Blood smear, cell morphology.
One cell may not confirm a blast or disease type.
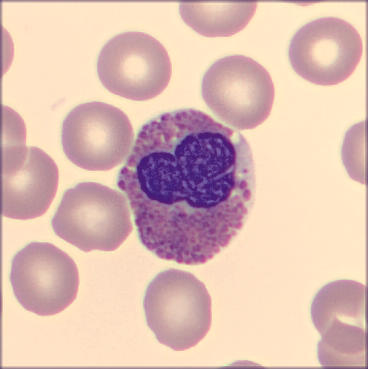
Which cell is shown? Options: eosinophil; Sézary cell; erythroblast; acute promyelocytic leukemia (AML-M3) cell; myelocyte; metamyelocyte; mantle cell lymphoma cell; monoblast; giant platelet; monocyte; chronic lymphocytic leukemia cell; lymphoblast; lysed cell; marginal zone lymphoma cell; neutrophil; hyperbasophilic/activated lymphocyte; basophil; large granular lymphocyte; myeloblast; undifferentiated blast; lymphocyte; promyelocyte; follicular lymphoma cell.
The cell is an eosinophil.